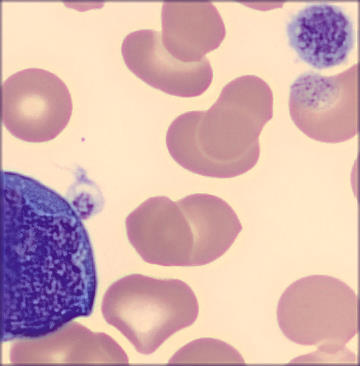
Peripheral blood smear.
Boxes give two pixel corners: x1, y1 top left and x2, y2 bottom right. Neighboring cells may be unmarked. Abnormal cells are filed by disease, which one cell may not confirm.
Giant platelet: x1=283 y1=3 x2=356 y2=70